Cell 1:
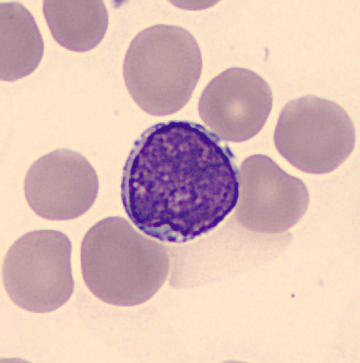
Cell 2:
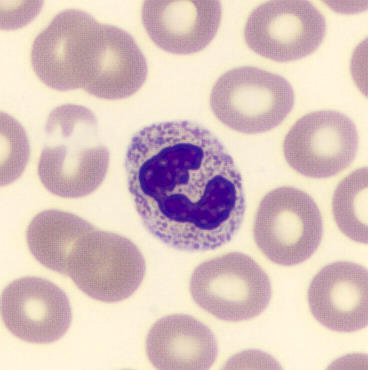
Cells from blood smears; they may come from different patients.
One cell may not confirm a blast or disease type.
Cell 1: chronic lymphocytic leukemia cell
Cell 2: neutrophil